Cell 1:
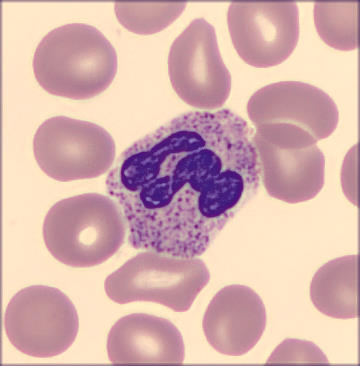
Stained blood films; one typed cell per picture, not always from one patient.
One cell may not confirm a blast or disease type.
Neutrophil.
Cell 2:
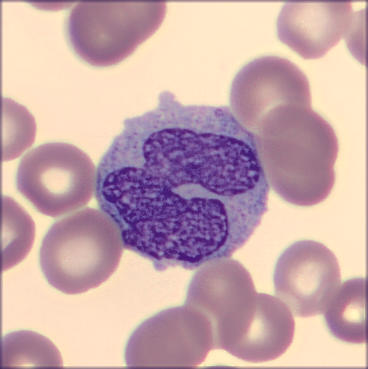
Monocyte.